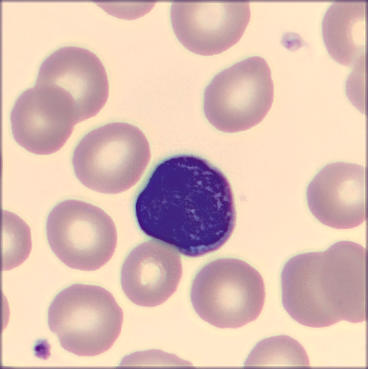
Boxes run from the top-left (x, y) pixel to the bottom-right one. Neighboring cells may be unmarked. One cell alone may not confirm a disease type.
Stained blood film.
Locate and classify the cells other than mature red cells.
Chronic lymphocytic leukemia cell: (133, 151) to (236, 257)